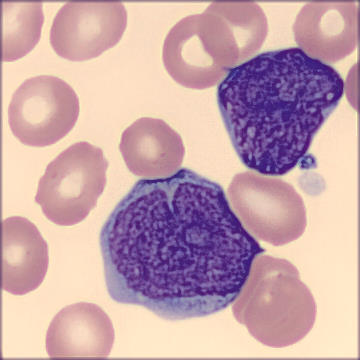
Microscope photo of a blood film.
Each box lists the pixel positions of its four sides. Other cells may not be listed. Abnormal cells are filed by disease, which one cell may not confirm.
Undifferentiated blast: left=96, top=166, right=260, bottom=321
Undifferentiated blast: left=215, top=46, right=344, bottom=176